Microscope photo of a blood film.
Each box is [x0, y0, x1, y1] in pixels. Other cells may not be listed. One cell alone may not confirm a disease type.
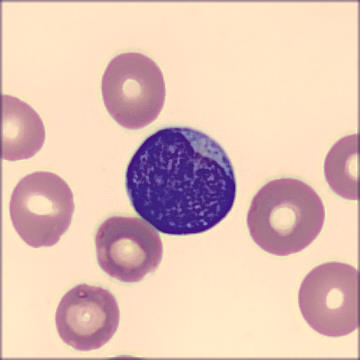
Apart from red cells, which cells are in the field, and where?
Lymphoblast: [124, 123, 238, 235]